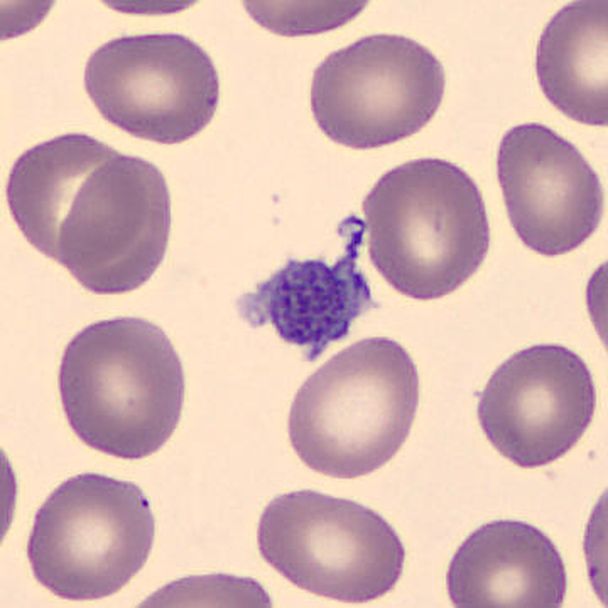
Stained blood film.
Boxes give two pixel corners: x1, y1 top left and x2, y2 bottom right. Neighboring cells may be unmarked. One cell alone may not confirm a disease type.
Giant platelet: x1=235 y1=256 x2=370 y2=361